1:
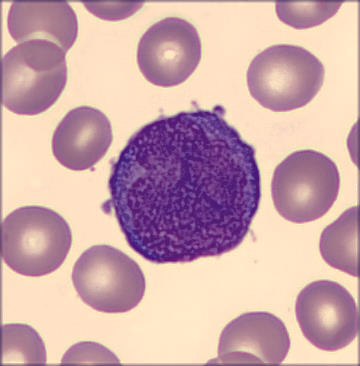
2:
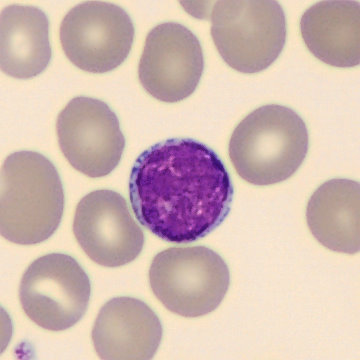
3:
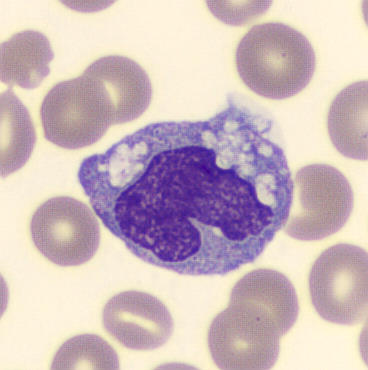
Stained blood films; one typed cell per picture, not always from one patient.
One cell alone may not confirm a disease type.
1: acute promyelocytic leukemia (AML-M3) cell
2: chronic lymphocytic leukemia cell
3: monocyte